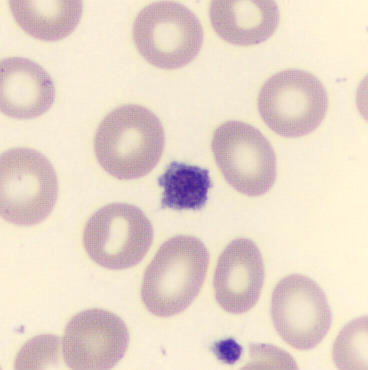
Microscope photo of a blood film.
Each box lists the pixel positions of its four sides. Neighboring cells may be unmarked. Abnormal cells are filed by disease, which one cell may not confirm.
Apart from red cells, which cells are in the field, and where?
Giant platelet: left=146, top=149, right=223, bottom=212